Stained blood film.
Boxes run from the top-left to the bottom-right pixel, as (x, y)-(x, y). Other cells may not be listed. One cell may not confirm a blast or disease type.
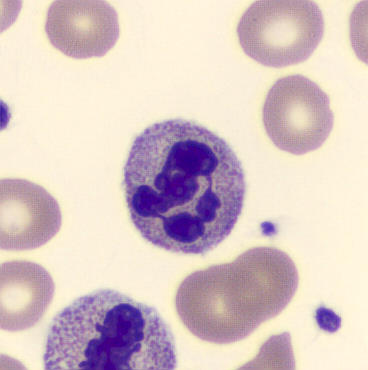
Neutrophil: (30, 267)-(173, 370)
Neutrophil: (120, 117)-(248, 258)